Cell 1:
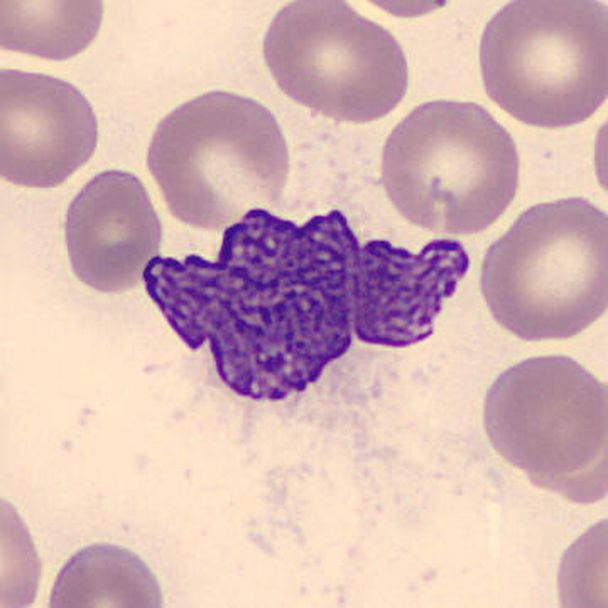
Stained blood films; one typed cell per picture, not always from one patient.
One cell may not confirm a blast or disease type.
Lysed cell.
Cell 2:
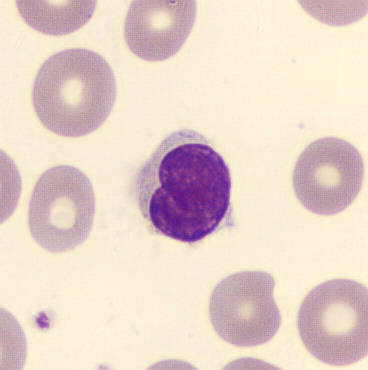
Sézary cell.
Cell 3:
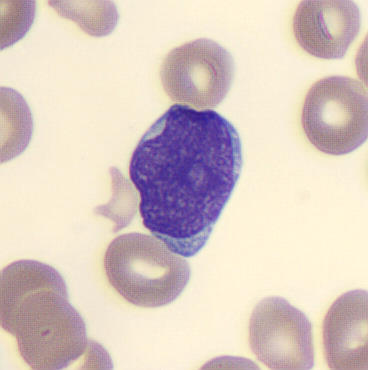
Undifferentiated blast.
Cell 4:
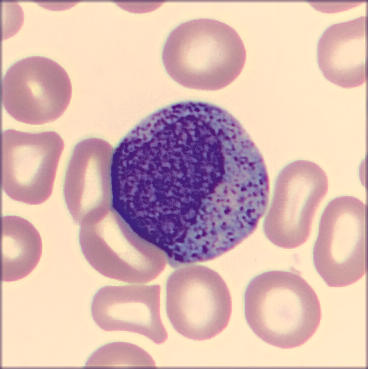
Myelocyte.